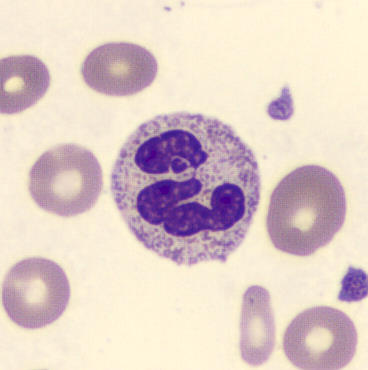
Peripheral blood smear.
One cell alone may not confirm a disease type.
Cell type: neutrophil.